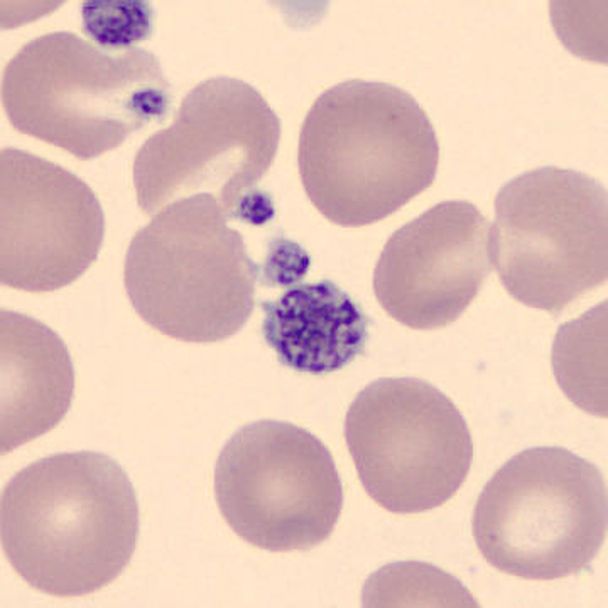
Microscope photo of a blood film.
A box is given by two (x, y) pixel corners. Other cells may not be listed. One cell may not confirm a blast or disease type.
(256, 241)-(408, 377): giant platelet